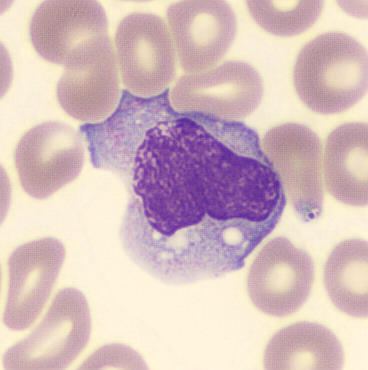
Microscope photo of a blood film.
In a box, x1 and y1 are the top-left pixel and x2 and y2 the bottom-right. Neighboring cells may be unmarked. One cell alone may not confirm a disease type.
Monocyte: x1=87 y1=86 x2=286 y2=288